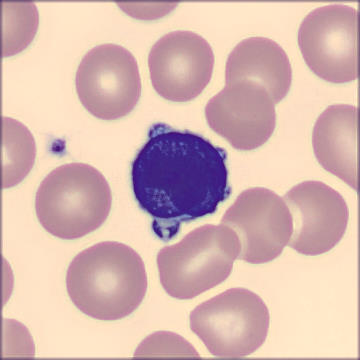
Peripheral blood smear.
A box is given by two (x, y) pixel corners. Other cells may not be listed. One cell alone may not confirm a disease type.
(130, 120)-(230, 235): Sézary cell